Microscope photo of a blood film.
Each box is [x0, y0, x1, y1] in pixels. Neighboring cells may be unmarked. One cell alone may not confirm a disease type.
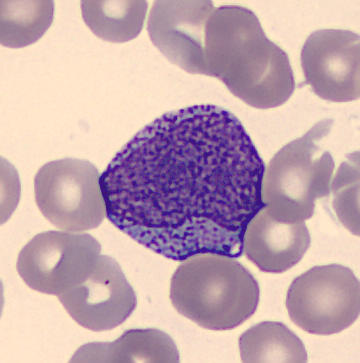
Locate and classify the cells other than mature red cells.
Promyelocyte: [96, 103, 266, 264]